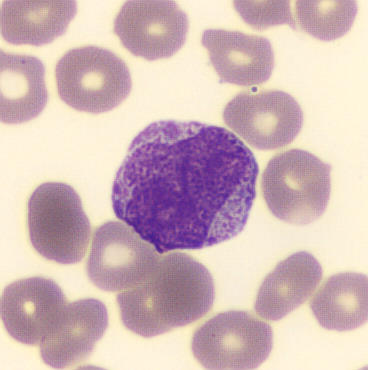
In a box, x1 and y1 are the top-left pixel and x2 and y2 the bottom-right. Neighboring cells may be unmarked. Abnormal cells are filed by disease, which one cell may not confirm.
Microscope photo of a blood film.
x1=110 y1=115 x2=260 y2=252: acute promyelocytic leukemia (AML-M3) cell